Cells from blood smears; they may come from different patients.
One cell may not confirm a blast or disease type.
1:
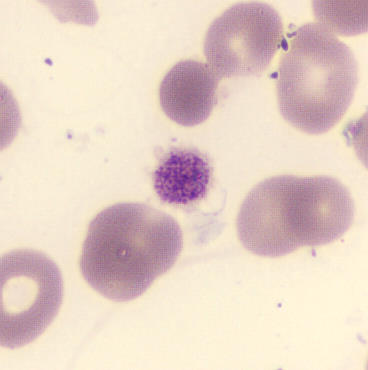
Giant platelet.
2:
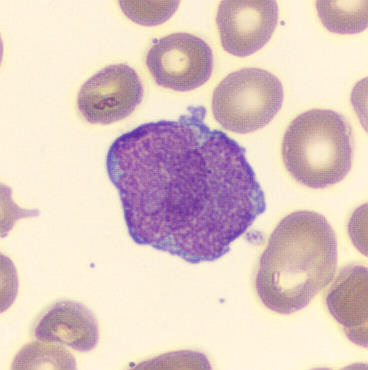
Acute promyelocytic leukemia (AML-M3) cell.
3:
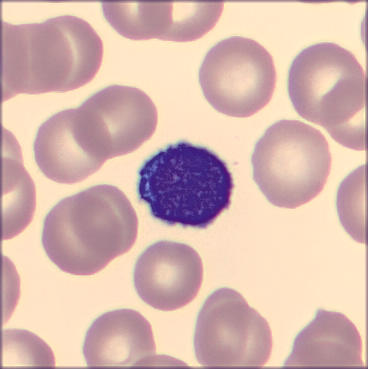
Lymphocyte.
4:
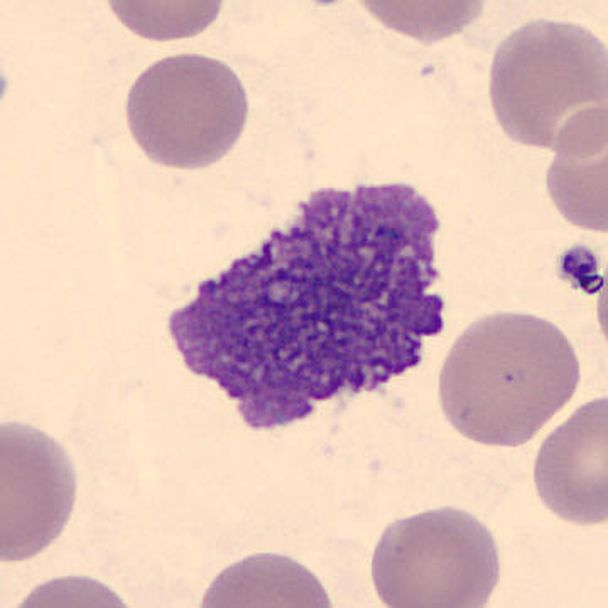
Lysed cell.